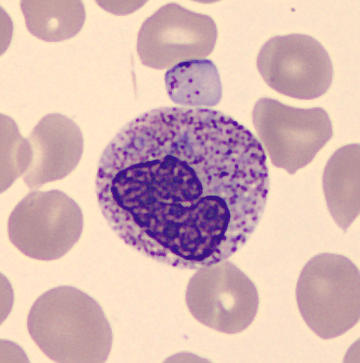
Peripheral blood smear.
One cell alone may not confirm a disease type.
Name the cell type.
The cell is a metamyelocyte.